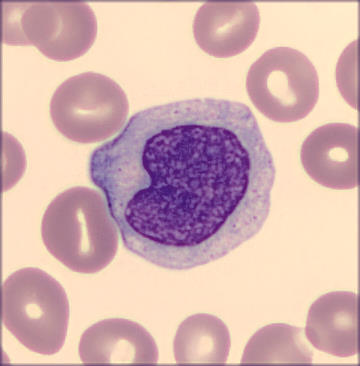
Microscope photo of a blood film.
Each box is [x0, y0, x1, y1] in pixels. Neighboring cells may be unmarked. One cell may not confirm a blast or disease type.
Monocyte: [88, 95, 277, 273]